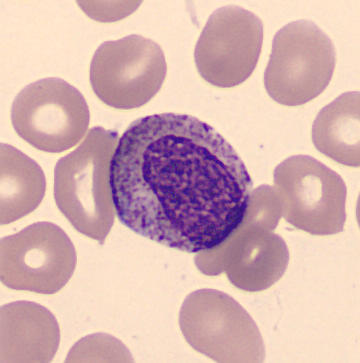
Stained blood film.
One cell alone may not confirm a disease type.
This is a myelocyte.